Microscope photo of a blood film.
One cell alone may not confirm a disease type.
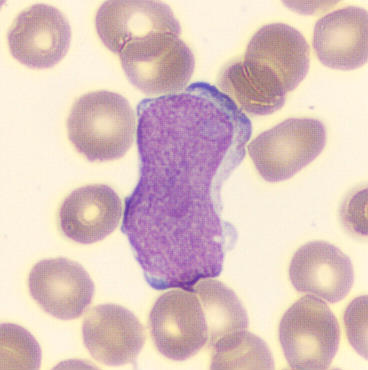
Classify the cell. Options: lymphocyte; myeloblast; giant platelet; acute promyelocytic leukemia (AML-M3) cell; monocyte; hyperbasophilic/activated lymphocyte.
The cell is an acute promyelocytic leukemia (AML-M3) cell.